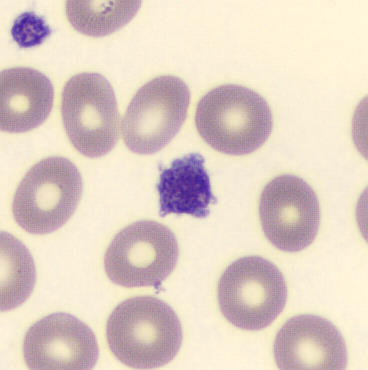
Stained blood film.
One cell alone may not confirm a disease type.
Giant platelet.